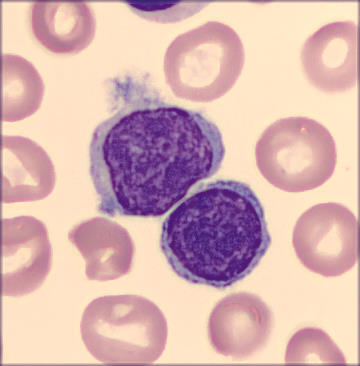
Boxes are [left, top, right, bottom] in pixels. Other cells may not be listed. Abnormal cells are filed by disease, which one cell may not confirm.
Stained blood film.
3 cells are marked: chronic lymphocytic leukemia cell (3).
Chronic lymphocytic leukemia cell: [87, 77, 223, 218]
Chronic lymphocytic leukemia cell: [113, 1, 220, 23]
Chronic lymphocytic leukemia cell: [159, 177, 272, 289]